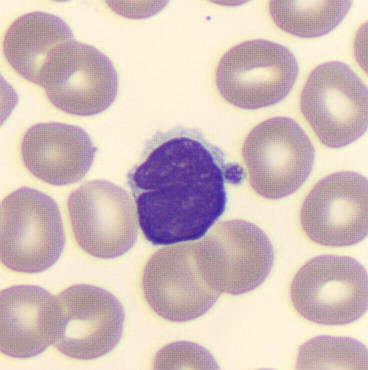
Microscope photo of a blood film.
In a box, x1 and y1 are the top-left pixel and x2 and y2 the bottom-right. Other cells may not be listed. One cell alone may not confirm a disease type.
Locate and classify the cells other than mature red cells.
Follicular lymphoma cell: x1=126 y1=124 x2=227 y2=248